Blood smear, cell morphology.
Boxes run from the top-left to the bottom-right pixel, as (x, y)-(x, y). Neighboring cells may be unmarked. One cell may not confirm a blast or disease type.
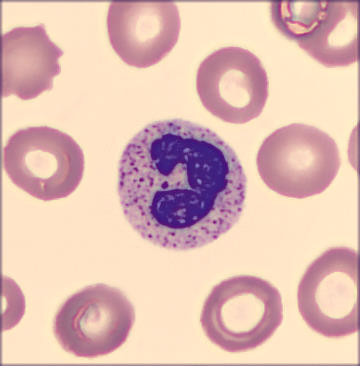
(114, 116)-(248, 253): neutrophil